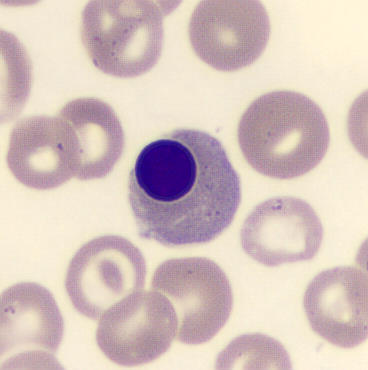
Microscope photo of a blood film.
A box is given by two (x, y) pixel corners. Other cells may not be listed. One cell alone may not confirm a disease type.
(127, 125)-(241, 248): erythroblast